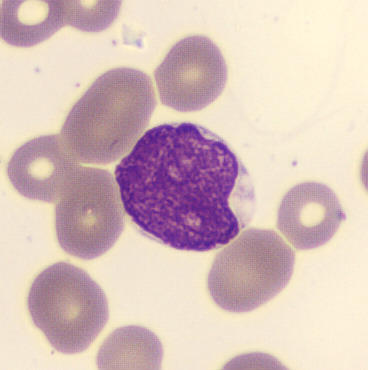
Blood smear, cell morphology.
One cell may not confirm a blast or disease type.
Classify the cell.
Myeloblast.